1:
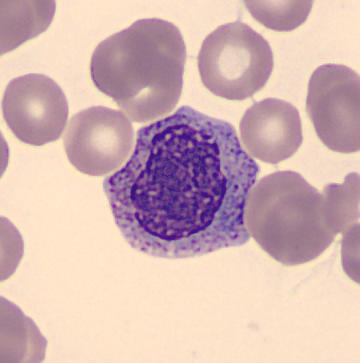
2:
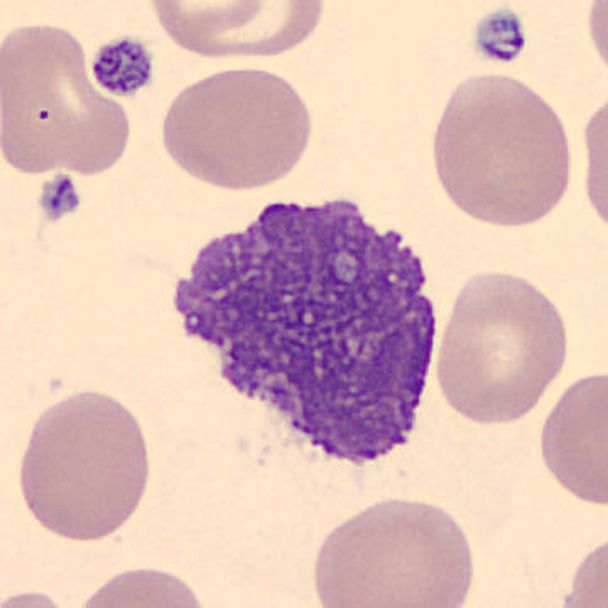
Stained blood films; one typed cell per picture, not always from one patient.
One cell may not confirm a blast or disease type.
1: myelocyte
2: lysed cell